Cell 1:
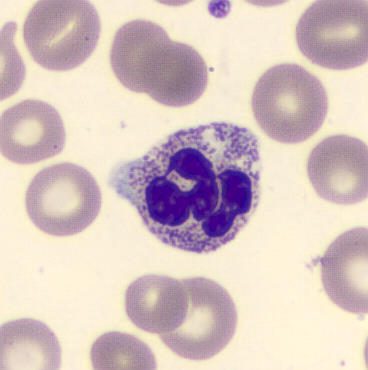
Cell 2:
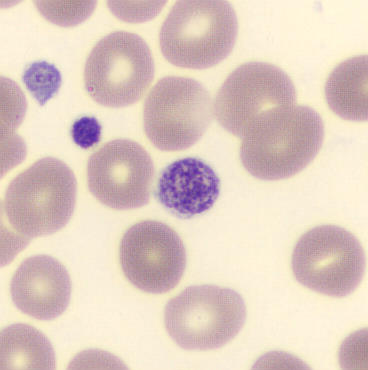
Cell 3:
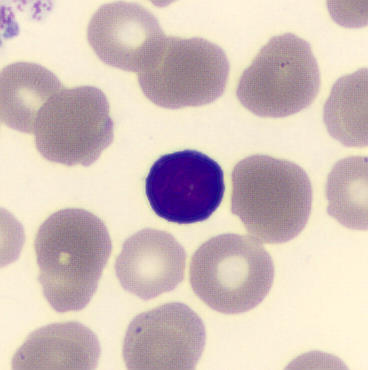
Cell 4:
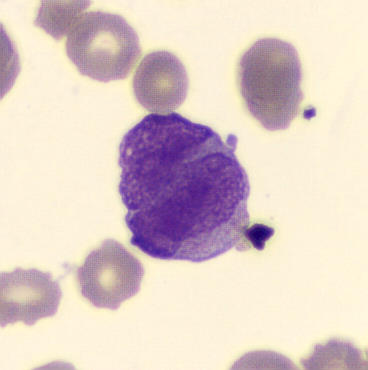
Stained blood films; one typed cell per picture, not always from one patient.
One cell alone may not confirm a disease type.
Cell 1: neutrophil
Cell 2: giant platelet
Cell 3: chronic lymphocytic leukemia cell
Cell 4: acute promyelocytic leukemia (AML-M3) cell